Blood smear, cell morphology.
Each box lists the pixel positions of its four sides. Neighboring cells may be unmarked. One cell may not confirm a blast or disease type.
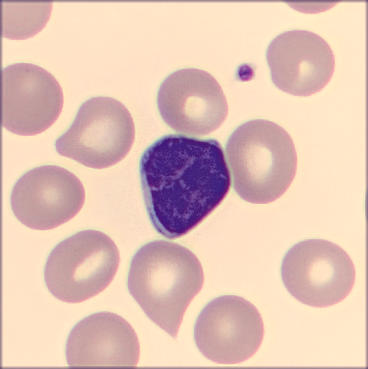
left=137, top=133, right=230, bottom=238: chronic lymphocytic leukemia cell